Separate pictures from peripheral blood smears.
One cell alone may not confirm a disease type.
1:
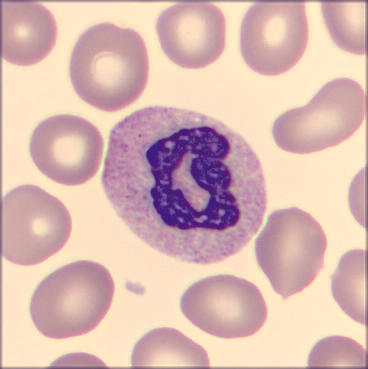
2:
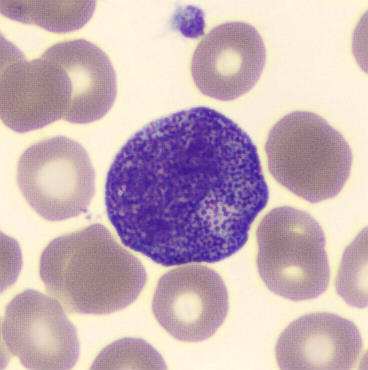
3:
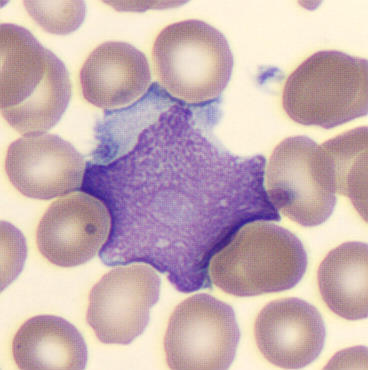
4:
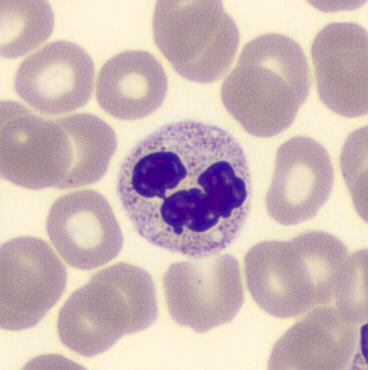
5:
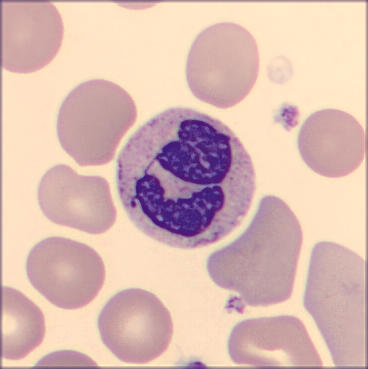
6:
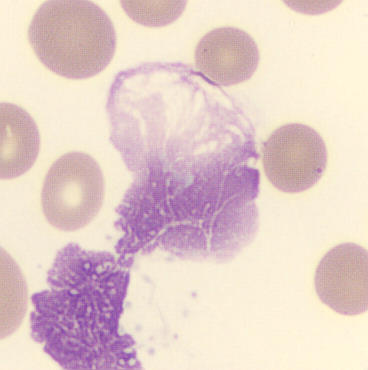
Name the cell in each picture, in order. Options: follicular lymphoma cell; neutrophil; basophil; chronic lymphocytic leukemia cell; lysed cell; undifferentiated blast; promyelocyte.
1: neutrophil
2: promyelocyte
3: undifferentiated blast
4: neutrophil
5: neutrophil
6: lysed cell